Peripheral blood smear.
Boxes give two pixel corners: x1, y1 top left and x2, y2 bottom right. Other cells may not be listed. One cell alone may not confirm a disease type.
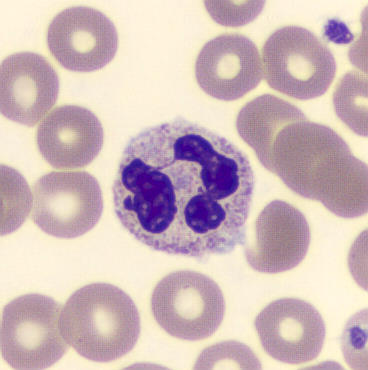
Neutrophil: x1=109 y1=118 x2=255 y2=262